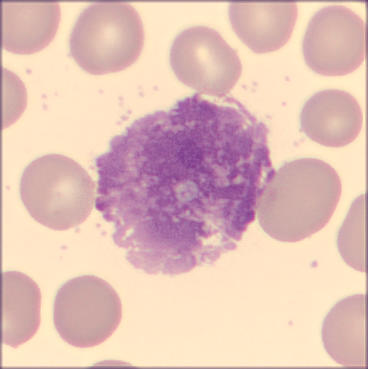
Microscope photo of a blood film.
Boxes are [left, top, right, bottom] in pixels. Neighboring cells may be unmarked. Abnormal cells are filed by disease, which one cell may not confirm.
Lysed cell: [93, 96, 271, 277]